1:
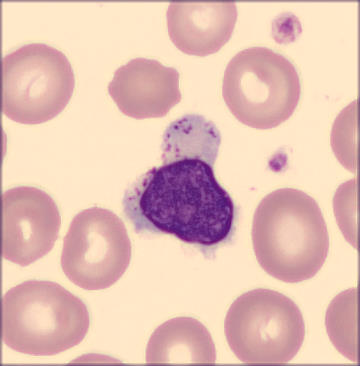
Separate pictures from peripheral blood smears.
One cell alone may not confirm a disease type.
Large granular lymphocyte.
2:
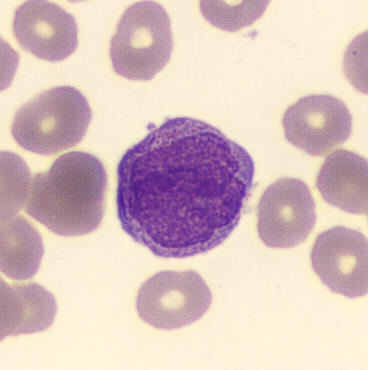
Acute promyelocytic leukemia (AML-M3) cell.
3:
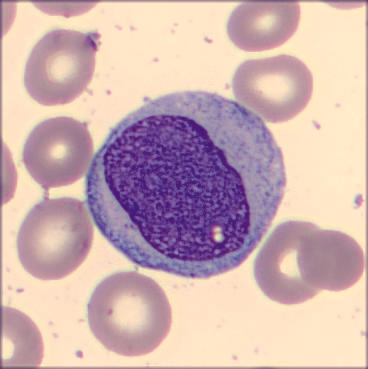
Monoblast.
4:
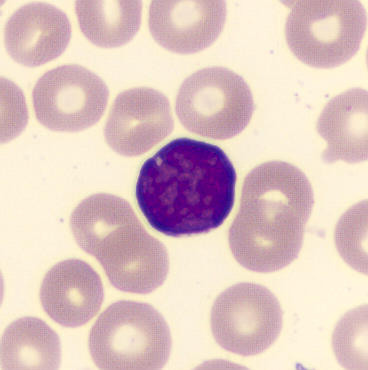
Follicular lymphoma cell.
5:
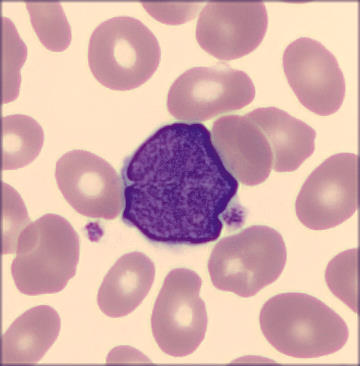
Lymphoblast.
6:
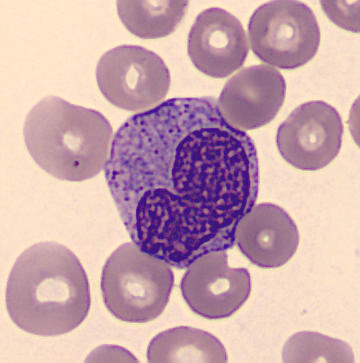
Metamyelocyte.